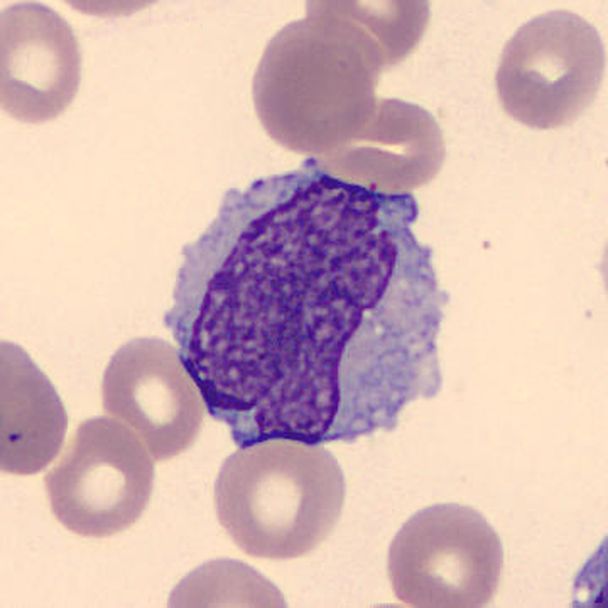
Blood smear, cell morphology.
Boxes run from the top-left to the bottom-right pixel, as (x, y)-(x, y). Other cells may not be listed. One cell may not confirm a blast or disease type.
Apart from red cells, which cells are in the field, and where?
Monoblast: (163, 162)-(453, 454)